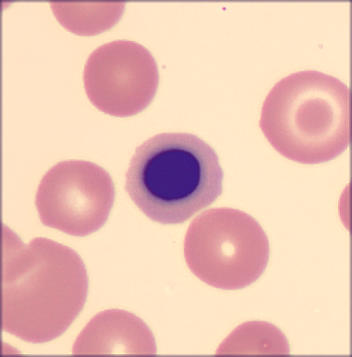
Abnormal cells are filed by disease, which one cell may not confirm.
Stained blood film.
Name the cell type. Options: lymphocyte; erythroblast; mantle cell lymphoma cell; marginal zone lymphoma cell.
Erythroblast.